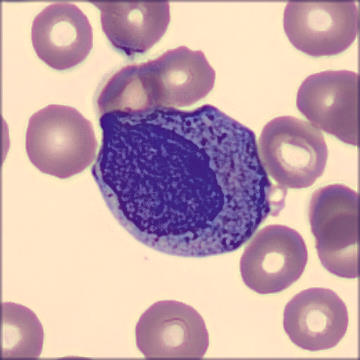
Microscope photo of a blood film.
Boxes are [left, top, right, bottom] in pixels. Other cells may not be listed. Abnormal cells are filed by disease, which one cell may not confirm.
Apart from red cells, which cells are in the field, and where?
Acute promyelocytic leukemia (AML-M3) cell: [93, 100, 270, 257]